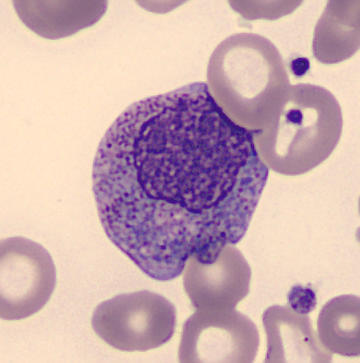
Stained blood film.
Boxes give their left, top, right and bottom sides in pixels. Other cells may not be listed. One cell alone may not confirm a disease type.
Promyelocyte: left=89, top=80, right=266, bottom=281